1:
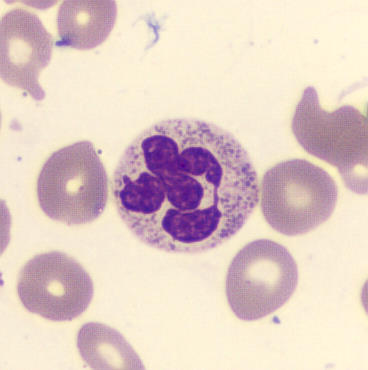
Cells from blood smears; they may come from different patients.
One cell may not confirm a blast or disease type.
Neutrophil.
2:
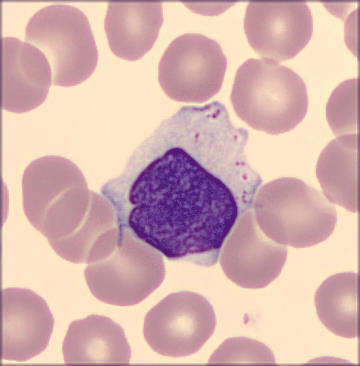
Large granular lymphocyte.
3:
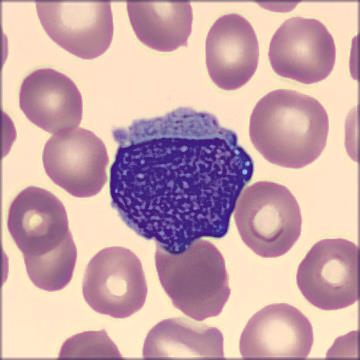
Lymphoblast.
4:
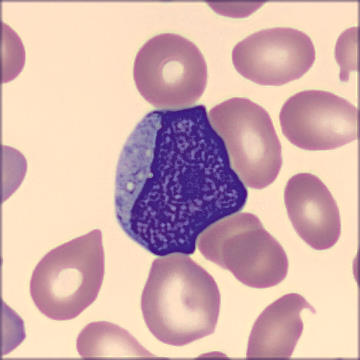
Undifferentiated blast.